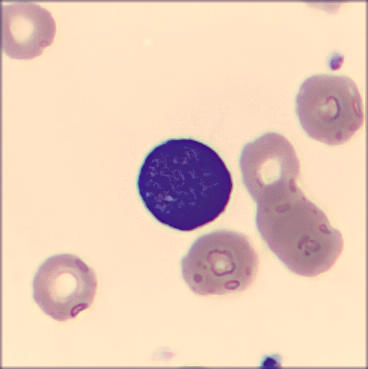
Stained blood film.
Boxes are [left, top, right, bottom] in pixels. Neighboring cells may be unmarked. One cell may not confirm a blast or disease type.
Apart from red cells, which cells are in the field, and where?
Lymphoblast: [134, 134, 233, 232]